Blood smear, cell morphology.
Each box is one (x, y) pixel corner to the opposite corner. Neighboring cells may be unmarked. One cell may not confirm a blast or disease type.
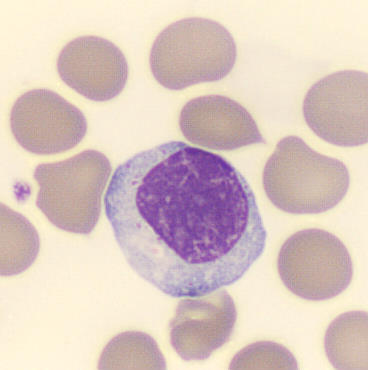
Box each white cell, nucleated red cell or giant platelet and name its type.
Large granular lymphocyte: (101, 137) to (268, 298)